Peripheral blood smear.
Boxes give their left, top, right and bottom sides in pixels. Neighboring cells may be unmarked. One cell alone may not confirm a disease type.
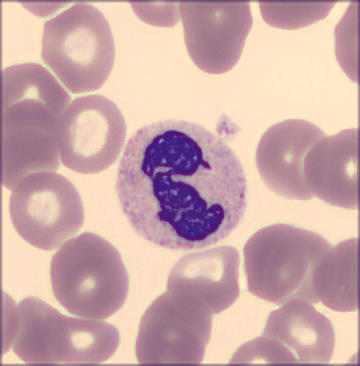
Neutrophil: left=114, top=117, right=248, bottom=253